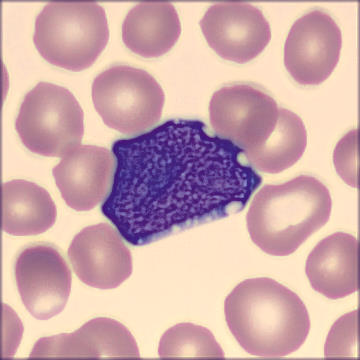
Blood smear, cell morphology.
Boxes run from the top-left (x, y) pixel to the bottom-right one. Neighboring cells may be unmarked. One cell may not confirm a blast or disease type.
Lymphoblast: (98, 114) to (258, 247)